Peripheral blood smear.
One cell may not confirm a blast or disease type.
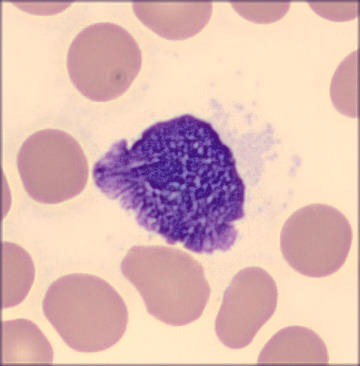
Cell type: lysed cell.